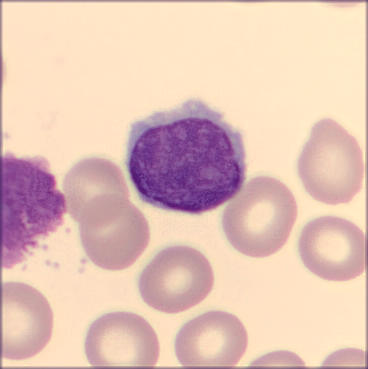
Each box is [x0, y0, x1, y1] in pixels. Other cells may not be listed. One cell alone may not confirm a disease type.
Blood smear, cell morphology.
[124, 98, 246, 214]: marginal zone lymphoma cell